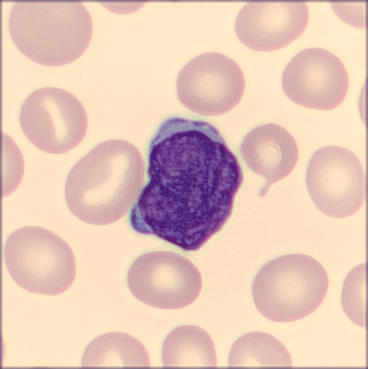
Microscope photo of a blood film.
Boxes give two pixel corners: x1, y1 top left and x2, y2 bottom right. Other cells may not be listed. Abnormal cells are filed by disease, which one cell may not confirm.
x1=129 y1=114 x2=242 y2=250: Sézary cell